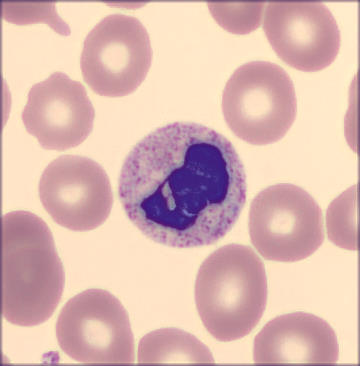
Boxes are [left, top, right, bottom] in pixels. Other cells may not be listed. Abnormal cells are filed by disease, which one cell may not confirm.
Blood smear, cell morphology.
Neutrophil: [117, 119, 247, 249]